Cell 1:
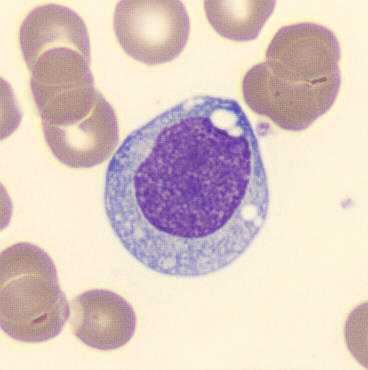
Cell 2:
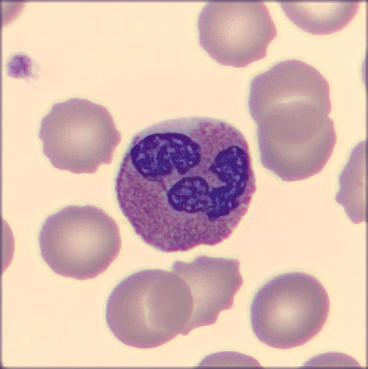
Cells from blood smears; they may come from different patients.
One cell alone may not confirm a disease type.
Cell 1: monoblast
Cell 2: eosinophil